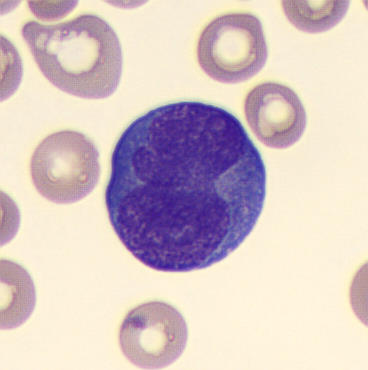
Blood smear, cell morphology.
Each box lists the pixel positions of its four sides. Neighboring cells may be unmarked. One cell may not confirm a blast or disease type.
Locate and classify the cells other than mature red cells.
Acute promyelocytic leukemia (AML-M3) cell: left=101, top=97, right=271, bottom=276